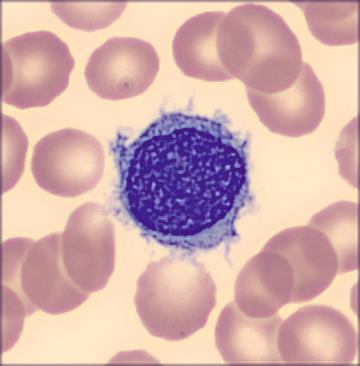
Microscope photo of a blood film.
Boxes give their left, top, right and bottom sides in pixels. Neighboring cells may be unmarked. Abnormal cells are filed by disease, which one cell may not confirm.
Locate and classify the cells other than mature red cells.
Marginal zone lymphoma cell: left=110, top=106, right=254, bottom=253